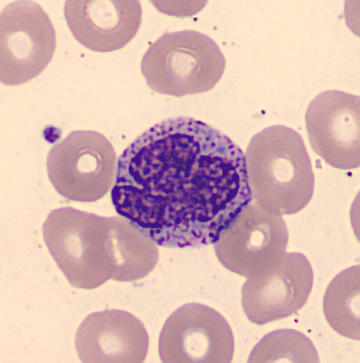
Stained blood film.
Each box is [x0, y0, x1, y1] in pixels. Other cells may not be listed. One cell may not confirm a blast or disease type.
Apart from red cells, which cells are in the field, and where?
Metamyelocyte: [108, 114, 248, 249]